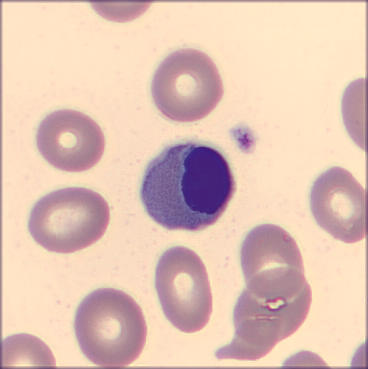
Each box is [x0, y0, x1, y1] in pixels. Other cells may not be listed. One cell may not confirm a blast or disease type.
Peripheral blood smear.
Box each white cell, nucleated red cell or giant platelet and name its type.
Erythroblast: [138, 138, 234, 232]